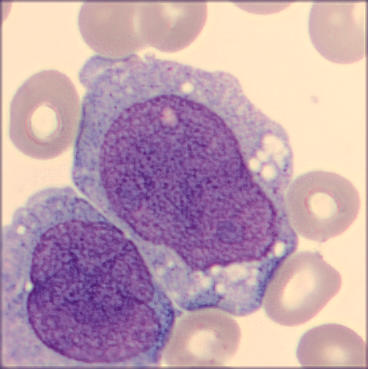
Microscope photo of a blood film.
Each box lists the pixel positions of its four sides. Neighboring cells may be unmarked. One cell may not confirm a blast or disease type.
Monoblast: left=3, top=186, right=176, bottom=365
Monoblast: left=62, top=46, right=296, bottom=318